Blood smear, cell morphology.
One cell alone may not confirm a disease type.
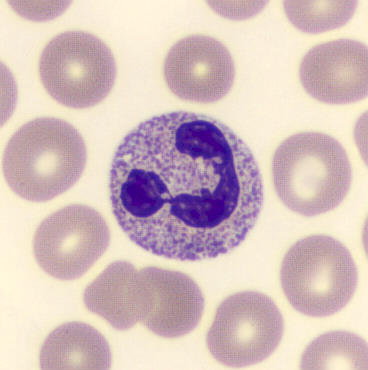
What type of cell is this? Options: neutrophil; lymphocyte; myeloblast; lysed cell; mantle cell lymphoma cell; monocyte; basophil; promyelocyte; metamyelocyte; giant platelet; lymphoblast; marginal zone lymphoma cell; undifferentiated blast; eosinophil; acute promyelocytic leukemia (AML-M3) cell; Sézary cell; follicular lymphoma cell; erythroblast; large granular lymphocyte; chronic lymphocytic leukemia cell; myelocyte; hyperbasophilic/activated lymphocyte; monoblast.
Neutrophil.